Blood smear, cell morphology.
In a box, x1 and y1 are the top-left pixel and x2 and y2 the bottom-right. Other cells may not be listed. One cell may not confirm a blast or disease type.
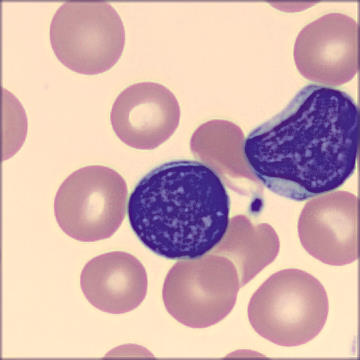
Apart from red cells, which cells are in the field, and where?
Chronic lymphocytic leukemia cell: x1=127 y1=157 x2=231 y2=259
Chronic lymphocytic leukemia cell: x1=243 y1=82 x2=359 y2=201